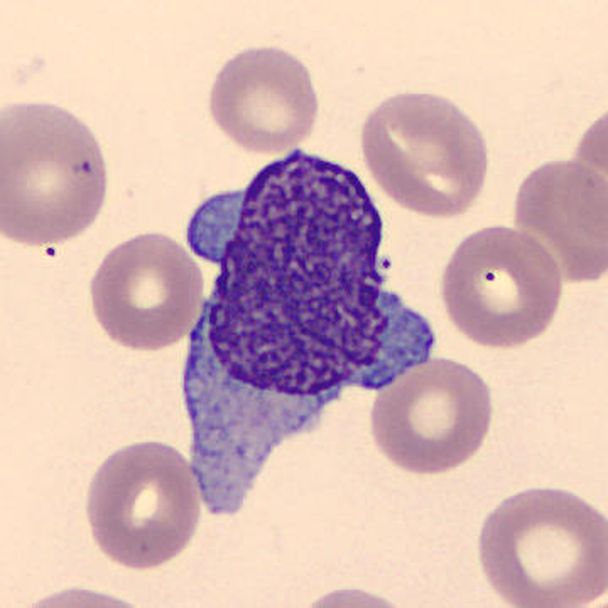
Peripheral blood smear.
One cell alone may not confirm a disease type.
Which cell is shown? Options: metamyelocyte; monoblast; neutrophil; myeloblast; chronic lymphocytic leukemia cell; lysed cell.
This is a monoblast.